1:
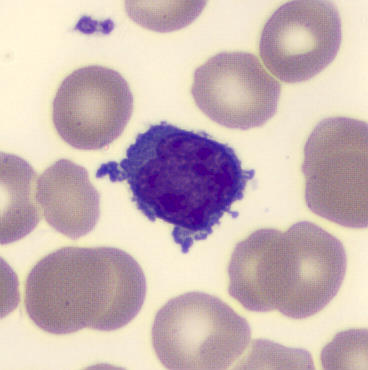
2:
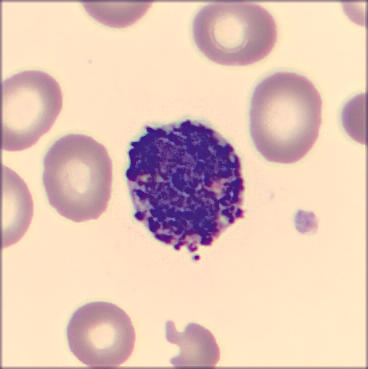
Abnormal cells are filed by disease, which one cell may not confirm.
Stained blood films; one typed cell per picture, not always from one patient.
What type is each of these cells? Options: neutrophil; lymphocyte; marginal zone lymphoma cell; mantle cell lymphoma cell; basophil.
1: lymphocyte
2: basophil